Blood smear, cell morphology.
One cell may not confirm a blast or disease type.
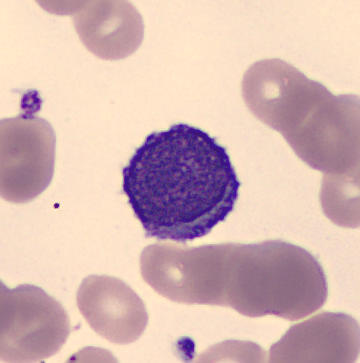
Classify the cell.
Acute promyelocytic leukemia (AML-M3) cell.